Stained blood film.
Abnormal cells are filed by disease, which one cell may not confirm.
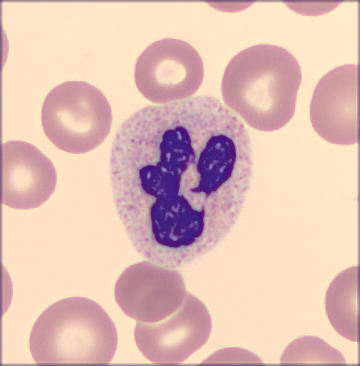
This is a neutrophil.